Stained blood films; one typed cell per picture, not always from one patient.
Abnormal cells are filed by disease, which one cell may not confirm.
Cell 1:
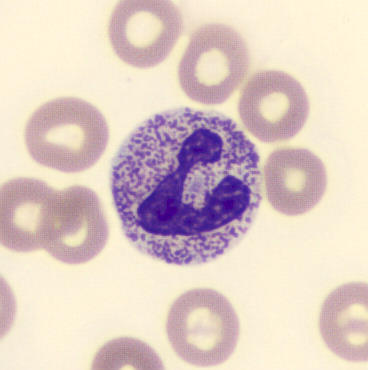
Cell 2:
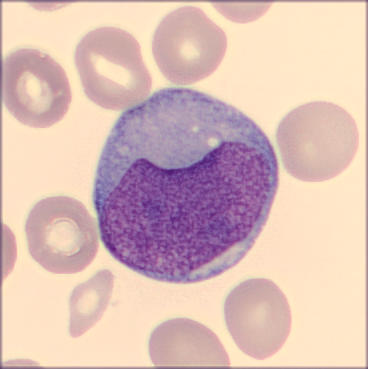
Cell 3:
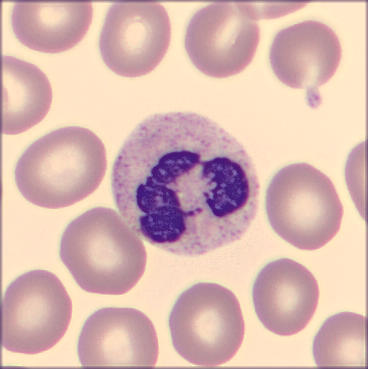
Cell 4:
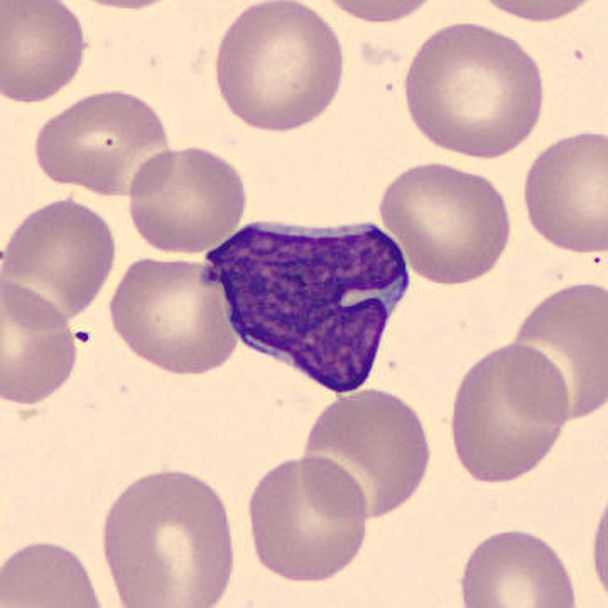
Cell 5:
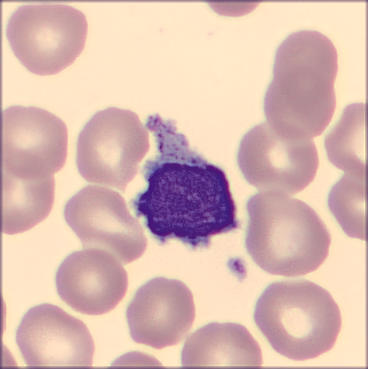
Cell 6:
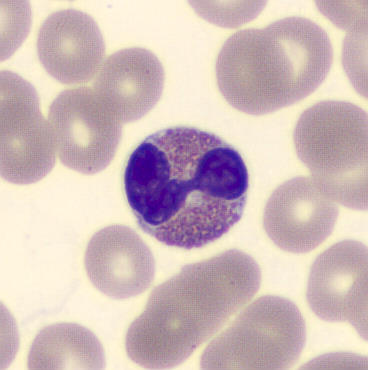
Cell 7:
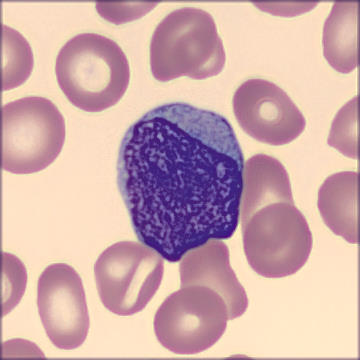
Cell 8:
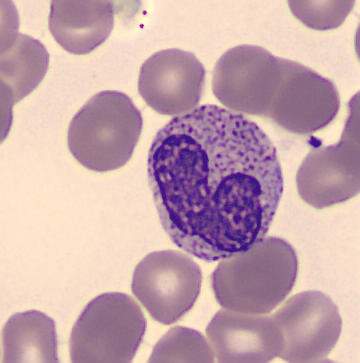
Cell 1: neutrophil
Cell 2: monoblast
Cell 3: neutrophil
Cell 4: follicular lymphoma cell
Cell 5: lymphocyte
Cell 6: eosinophil
Cell 7: undifferentiated blast
Cell 8: metamyelocyte